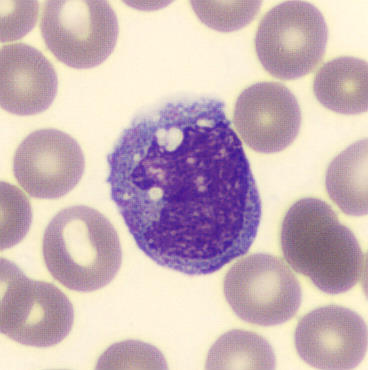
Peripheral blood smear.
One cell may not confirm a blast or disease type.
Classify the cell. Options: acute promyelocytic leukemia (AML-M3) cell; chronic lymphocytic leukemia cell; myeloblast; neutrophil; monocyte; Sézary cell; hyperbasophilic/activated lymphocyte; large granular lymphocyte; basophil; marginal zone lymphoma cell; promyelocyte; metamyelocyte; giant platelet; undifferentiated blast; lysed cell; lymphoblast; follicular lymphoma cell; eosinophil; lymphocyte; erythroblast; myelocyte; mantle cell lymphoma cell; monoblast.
This is a monocyte.